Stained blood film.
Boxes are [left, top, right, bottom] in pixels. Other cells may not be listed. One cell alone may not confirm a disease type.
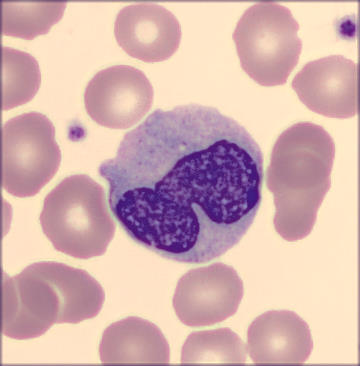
[101, 103, 265, 266]: monocyte